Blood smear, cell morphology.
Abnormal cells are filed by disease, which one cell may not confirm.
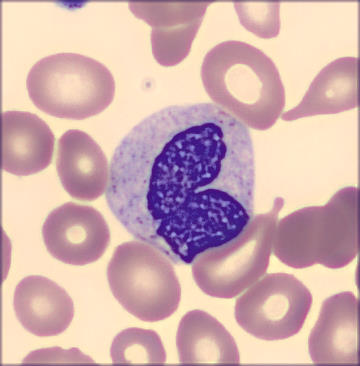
Metamyelocyte.